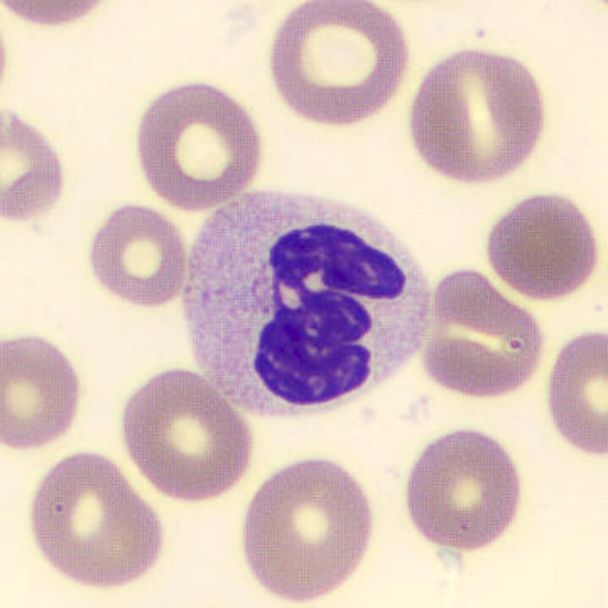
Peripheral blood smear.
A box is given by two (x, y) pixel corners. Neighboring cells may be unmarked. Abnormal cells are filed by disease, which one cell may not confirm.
Neutrophil: (180, 183)-(433, 421)